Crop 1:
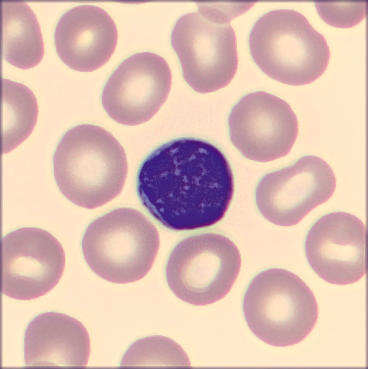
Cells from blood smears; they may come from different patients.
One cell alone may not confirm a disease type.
Chronic lymphocytic leukemia cell.
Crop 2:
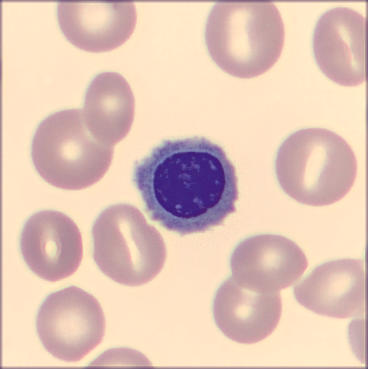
Erythroblast.
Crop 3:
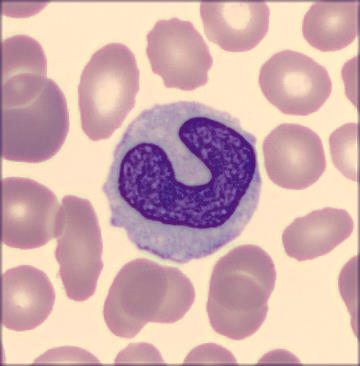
Monocyte.
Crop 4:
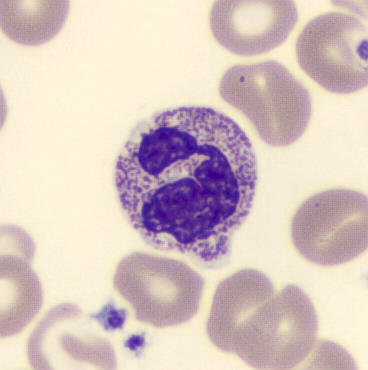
Neutrophil.
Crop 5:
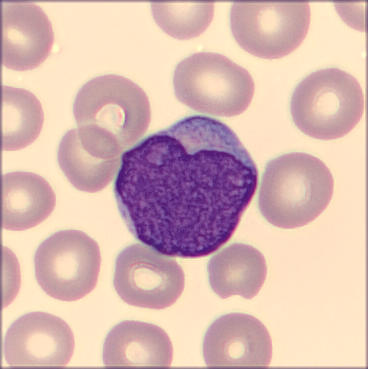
Myeloblast.
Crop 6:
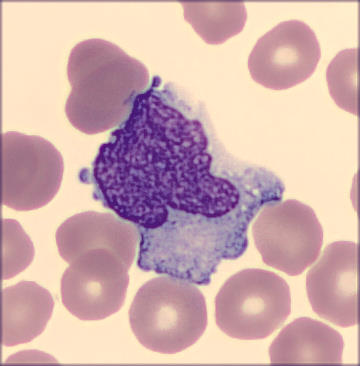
Monocyte.